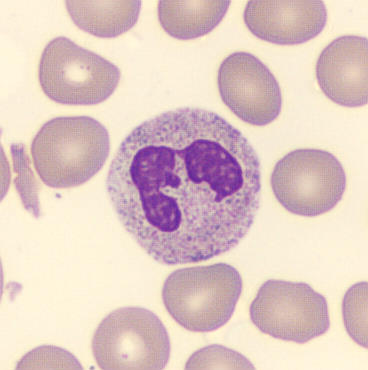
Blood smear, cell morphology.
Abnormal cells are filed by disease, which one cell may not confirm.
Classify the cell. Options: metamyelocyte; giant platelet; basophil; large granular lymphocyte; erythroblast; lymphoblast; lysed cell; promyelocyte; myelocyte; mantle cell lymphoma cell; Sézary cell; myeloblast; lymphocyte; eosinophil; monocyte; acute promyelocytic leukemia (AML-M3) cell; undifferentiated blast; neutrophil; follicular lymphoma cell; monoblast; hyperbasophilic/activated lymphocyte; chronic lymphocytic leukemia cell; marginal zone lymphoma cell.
The cell is a neutrophil.